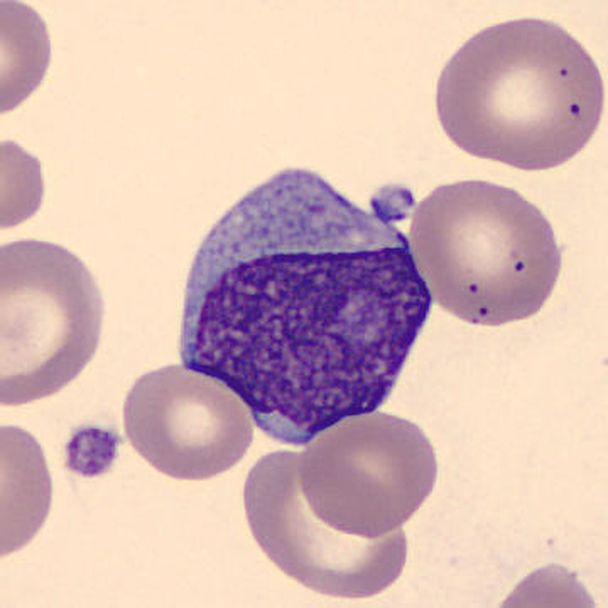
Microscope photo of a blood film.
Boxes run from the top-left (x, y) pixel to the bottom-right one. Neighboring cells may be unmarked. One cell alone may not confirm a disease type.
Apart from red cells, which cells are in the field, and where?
Myeloblast: (177, 170) to (433, 446)